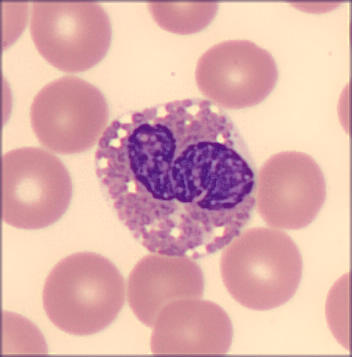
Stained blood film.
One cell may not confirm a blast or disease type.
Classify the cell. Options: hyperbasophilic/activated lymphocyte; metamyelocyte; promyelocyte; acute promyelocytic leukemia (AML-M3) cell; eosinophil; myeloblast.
Eosinophil.